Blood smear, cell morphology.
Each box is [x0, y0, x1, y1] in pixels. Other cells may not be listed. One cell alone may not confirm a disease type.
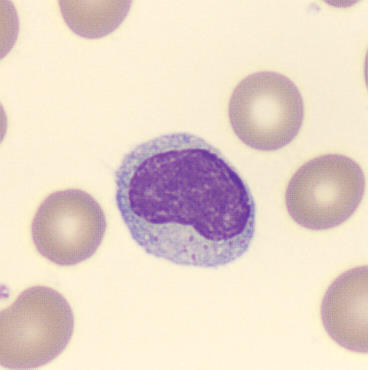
[113, 127, 258, 271]: large granular lymphocyte